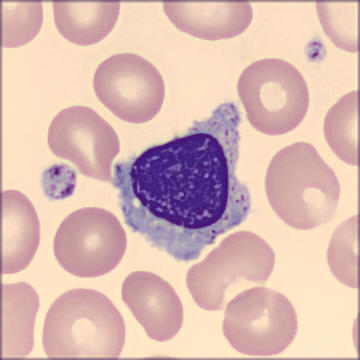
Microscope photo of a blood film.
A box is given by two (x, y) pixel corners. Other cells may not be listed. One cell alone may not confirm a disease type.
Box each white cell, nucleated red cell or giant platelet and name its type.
Large granular lymphocyte: (116, 104)-(251, 263)